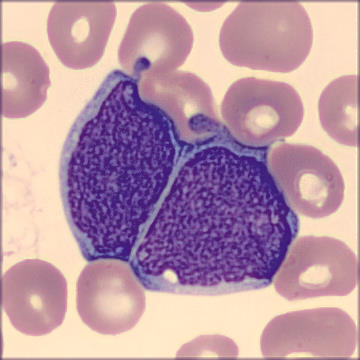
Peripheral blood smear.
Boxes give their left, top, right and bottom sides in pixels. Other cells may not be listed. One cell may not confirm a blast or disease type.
Undifferentiated blast: left=55, top=69, right=177, bottom=257
Lymphocyte: left=127, top=115, right=299, bottom=298